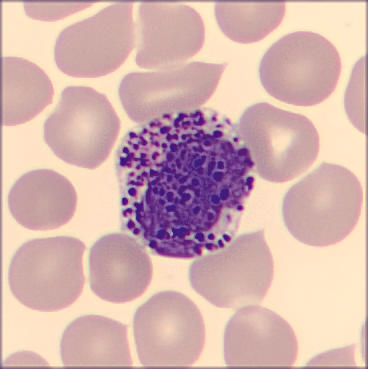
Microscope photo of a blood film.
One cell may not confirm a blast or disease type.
Basophil.